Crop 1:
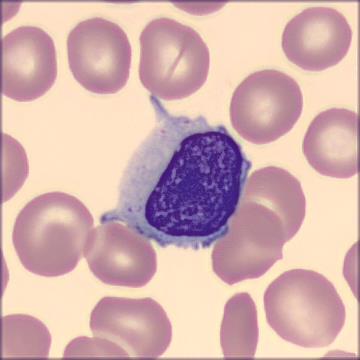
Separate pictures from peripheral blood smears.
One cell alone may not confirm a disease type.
Large granular lymphocyte.
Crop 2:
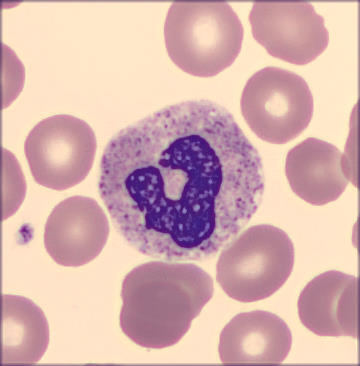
Neutrophil.